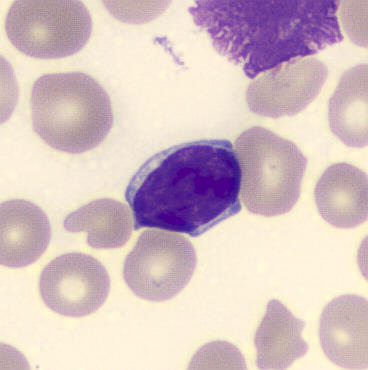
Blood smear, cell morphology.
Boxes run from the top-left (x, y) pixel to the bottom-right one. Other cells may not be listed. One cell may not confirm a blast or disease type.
Chronic lymphocytic leukemia cell: (124, 136) to (244, 238)
Lysed cell: (163, 0) to (366, 70)